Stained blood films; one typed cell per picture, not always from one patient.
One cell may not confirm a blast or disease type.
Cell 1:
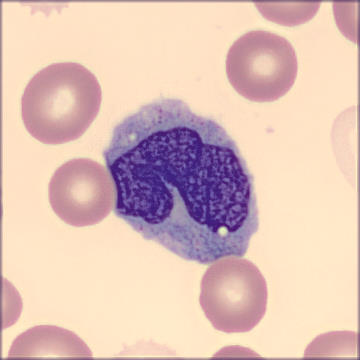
Monocyte.
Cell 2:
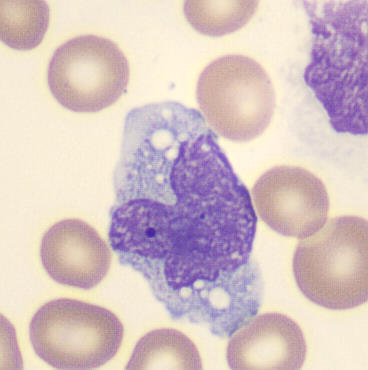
Monocyte.
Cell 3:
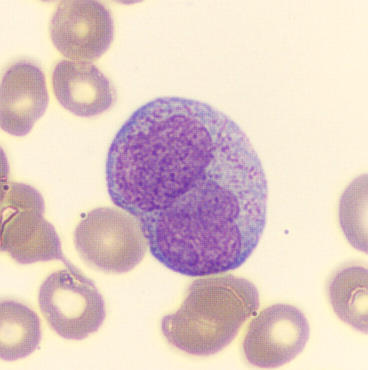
Acute promyelocytic leukemia (AML-M3) cell.